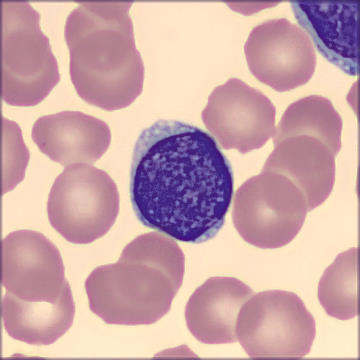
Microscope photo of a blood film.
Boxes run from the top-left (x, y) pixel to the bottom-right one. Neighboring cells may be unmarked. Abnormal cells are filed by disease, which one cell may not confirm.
(128, 117) to (233, 244): chronic lymphocytic leukemia cell